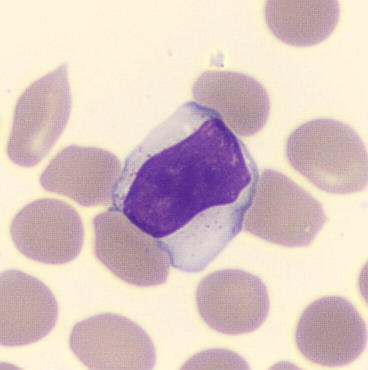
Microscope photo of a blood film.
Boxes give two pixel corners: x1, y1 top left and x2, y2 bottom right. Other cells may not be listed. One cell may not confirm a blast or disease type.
Hyperbasophilic/activated lymphocyte: x1=111 y1=101 x2=259 y2=275